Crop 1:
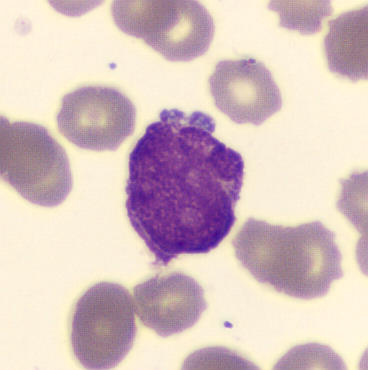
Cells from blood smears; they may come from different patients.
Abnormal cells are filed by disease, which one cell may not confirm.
Acute promyelocytic leukemia (AML-M3) cell.
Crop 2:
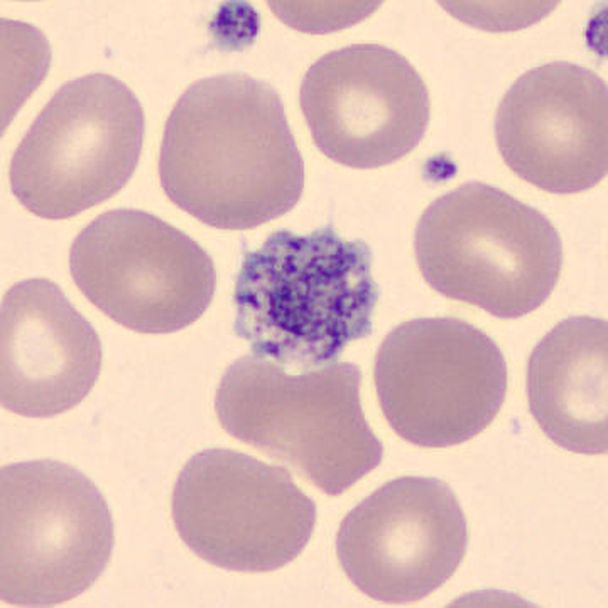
Giant platelet.